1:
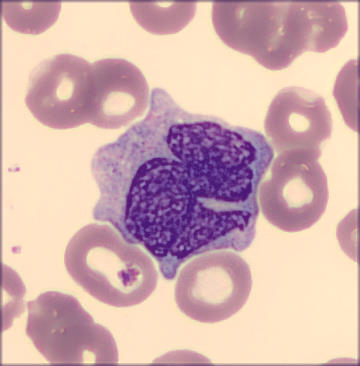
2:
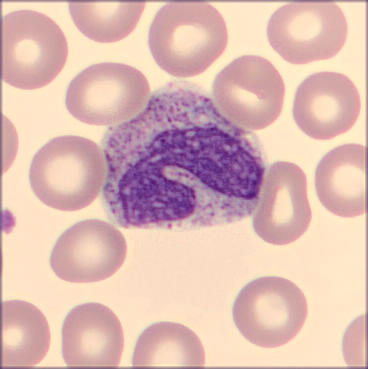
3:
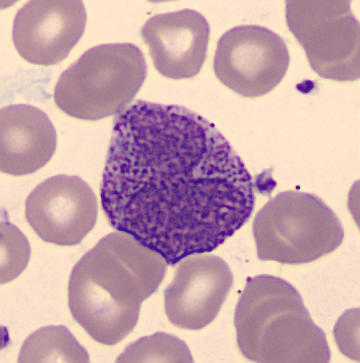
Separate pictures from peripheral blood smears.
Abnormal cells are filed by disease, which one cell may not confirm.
1: monocyte
2: neutrophil
3: promyelocyte